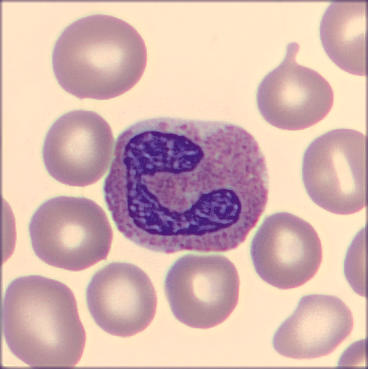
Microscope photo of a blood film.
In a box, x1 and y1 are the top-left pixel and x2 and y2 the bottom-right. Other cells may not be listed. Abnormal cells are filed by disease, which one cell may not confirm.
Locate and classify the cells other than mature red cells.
Eosinophil: x1=101 y1=115 x2=269 y2=256